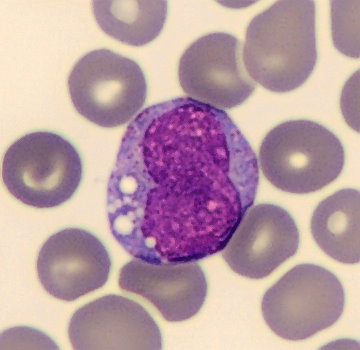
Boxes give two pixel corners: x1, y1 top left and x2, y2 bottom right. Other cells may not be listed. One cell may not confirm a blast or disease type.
Blood smear, cell morphology.
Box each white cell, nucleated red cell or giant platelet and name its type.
Monocyte: x1=103 y1=93 x2=260 y2=267